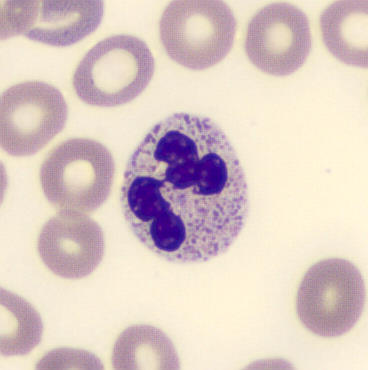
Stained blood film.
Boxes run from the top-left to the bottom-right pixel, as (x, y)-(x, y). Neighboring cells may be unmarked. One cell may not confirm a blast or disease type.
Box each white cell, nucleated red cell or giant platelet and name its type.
Neutrophil: (119, 109)-(253, 266)